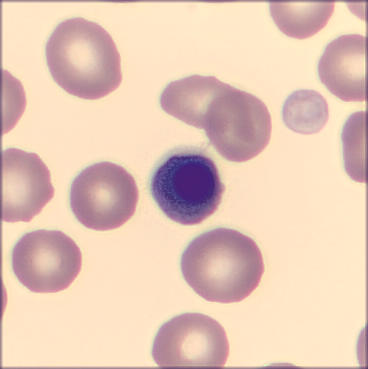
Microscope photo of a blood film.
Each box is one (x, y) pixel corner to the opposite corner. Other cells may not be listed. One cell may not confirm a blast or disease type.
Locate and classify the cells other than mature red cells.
Erythroblast: (148, 147) to (224, 225)